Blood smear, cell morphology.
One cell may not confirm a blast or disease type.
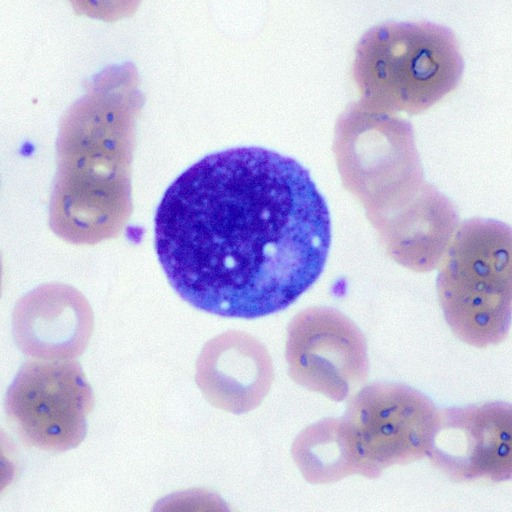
Large granular lymphocyte.